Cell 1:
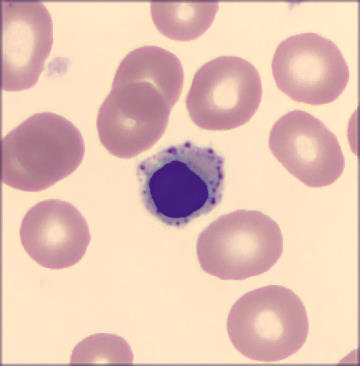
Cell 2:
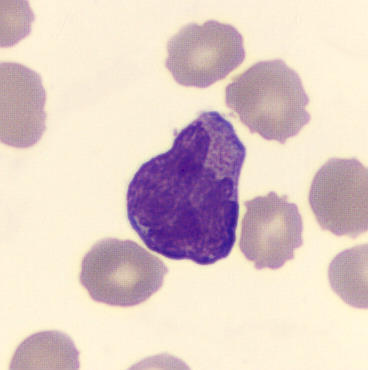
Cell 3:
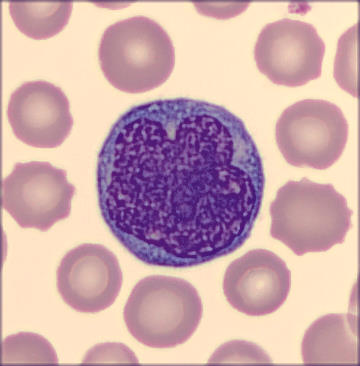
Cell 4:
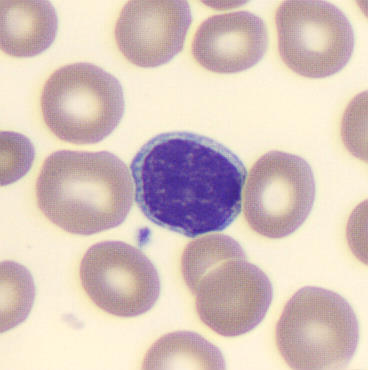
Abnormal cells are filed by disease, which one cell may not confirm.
Stained blood films; one typed cell per picture, not always from one patient.
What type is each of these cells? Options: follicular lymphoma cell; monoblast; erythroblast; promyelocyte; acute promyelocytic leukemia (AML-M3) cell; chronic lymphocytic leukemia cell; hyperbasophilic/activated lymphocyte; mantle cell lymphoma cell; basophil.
Cell 1: erythroblast
Cell 2: acute promyelocytic leukemia (AML-M3) cell
Cell 3: hyperbasophilic/activated lymphocyte
Cell 4: chronic lymphocytic leukemia cell